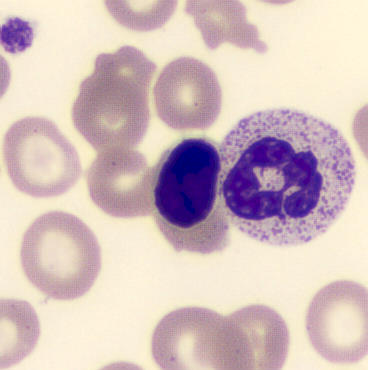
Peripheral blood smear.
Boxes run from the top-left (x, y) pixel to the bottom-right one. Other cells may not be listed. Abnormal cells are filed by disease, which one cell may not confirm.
Erythroblast: (150, 134) to (226, 254)